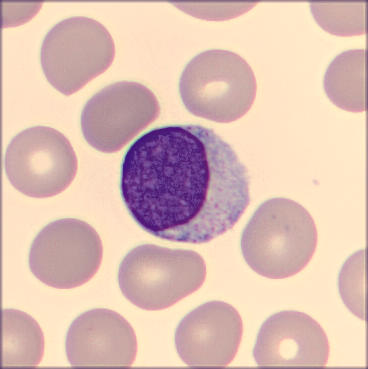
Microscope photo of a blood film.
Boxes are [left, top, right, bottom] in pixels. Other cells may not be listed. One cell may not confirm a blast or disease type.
Large granular lymphocyte: [119, 122, 249, 246]